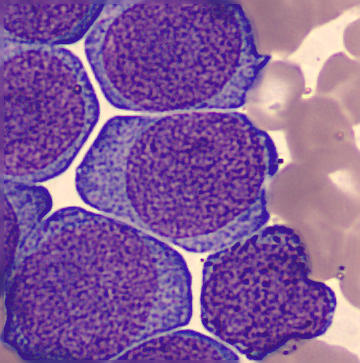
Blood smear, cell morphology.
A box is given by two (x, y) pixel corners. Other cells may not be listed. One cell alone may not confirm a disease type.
Monoblast: (8, 205)-(181, 347)
Monoblast: (79, 113)-(268, 252)
Monoblast: (81, 2)-(268, 104)
Monoblast: (197, 225)-(333, 361)
4 cells are marked: monoblast (4).